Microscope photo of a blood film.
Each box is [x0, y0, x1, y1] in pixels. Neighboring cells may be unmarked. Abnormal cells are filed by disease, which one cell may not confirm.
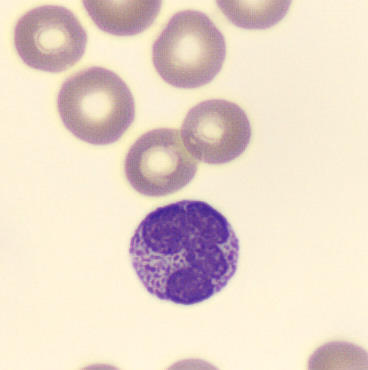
Basophil: [126, 196, 243, 307]